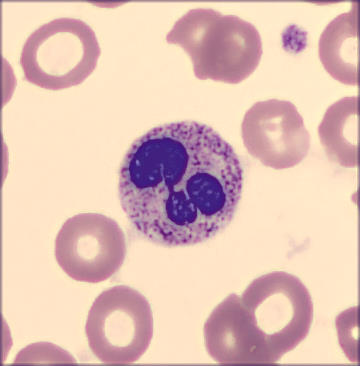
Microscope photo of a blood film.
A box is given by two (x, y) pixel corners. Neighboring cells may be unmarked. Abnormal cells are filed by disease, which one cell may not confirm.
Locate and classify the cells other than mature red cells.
Neutrophil: (116, 119)-(244, 248)